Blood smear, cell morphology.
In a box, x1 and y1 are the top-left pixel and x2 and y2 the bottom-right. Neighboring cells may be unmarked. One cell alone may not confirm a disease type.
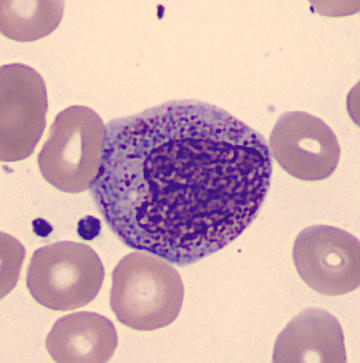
x1=87 y1=96 x2=274 y2=268: promyelocyte